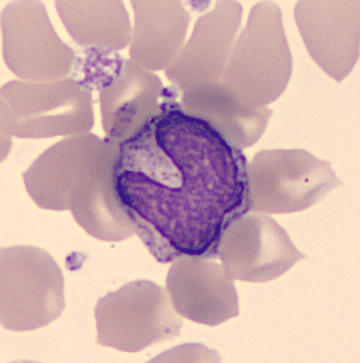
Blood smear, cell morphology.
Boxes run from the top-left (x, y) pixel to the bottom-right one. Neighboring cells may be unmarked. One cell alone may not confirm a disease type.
Metamyelocyte: (103, 95) to (252, 263)